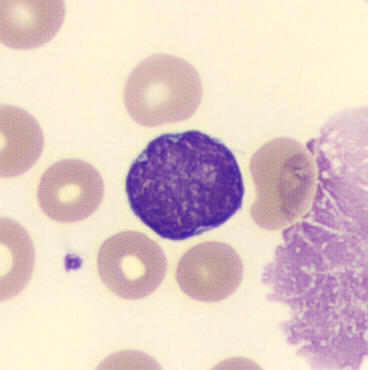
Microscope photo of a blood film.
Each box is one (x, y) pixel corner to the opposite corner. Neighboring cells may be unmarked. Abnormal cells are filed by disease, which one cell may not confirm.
Mantle cell lymphoma cell: (125, 127) to (246, 242)
Lysed cell: (282, 106) to (368, 352)